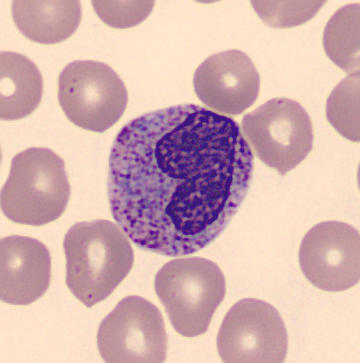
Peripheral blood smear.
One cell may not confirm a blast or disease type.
Metamyelocyte.